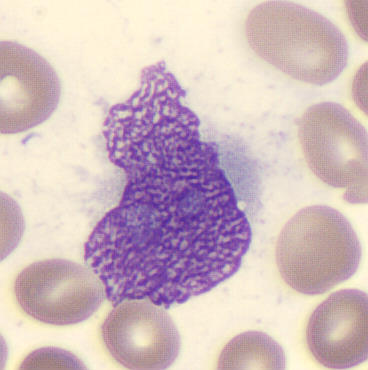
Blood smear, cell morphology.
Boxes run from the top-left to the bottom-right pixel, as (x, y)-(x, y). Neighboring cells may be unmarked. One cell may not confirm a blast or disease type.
Lysed cell: (83, 59)-(264, 318)